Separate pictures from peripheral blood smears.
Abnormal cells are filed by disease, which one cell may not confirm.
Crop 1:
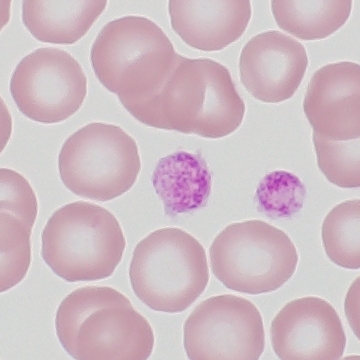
Giant platelet.
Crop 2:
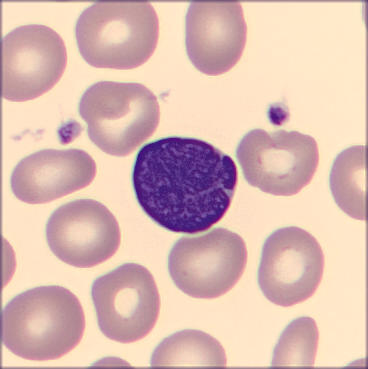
Follicular lymphoma cell.